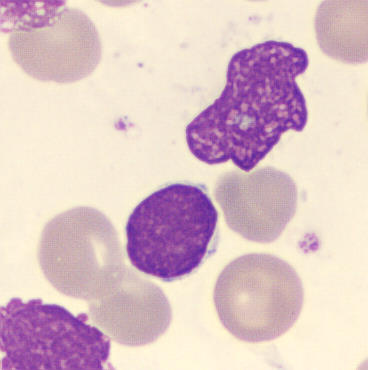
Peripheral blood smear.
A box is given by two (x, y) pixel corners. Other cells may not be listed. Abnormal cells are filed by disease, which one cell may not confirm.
(4, 279)-(108, 361): lysed cell
(123, 178)-(220, 283): follicular lymphoma cell
(181, 29)-(314, 169): lysed cell
3 cells are marked: lysed cell (2) and follicular lymphoma cell (1).